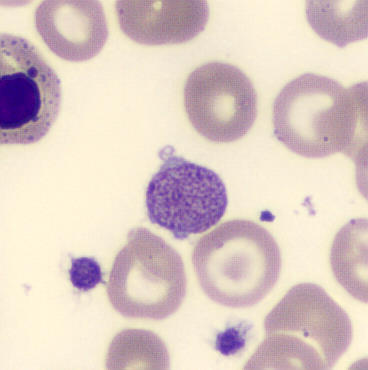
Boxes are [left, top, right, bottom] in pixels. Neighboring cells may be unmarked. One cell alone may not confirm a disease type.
Microscope photo of a blood film.
[143, 154, 227, 238]: giant platelet